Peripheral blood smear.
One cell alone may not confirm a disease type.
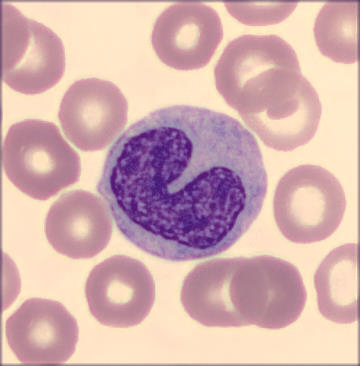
Monocyte.